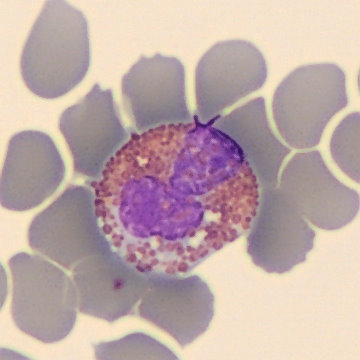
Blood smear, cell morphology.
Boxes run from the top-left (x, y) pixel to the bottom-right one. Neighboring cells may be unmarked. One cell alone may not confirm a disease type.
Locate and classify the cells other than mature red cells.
Eosinophil: (92, 115) to (261, 282)